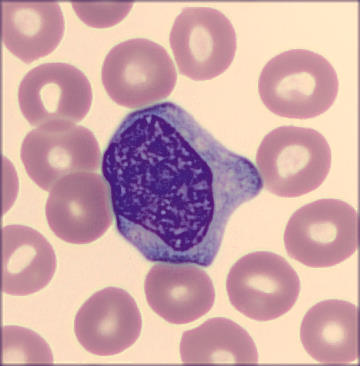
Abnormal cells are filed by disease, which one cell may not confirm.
Blood smear, cell morphology.
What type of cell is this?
The cell is a hyperbasophilic/activated lymphocyte.